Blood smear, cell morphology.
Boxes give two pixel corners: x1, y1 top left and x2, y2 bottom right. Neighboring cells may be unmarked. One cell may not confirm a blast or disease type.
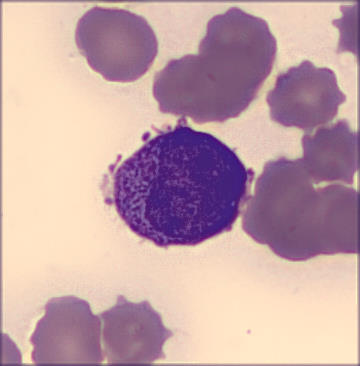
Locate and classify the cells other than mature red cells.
Acute promyelocytic leukemia (AML-M3) cell: x1=104 y1=122 x2=251 y2=250